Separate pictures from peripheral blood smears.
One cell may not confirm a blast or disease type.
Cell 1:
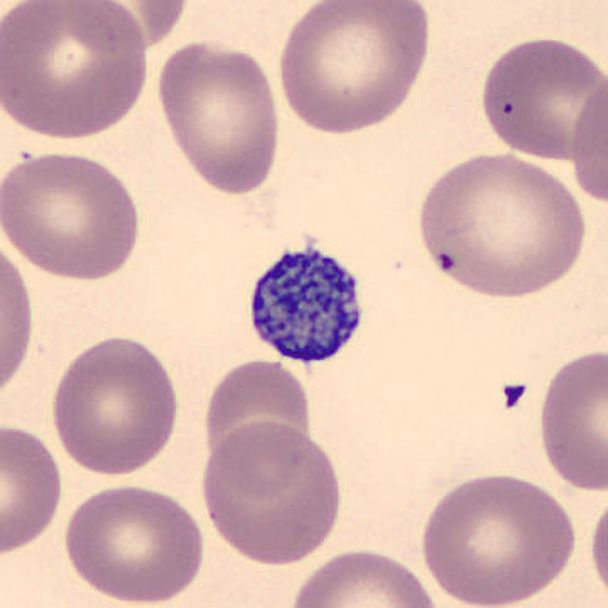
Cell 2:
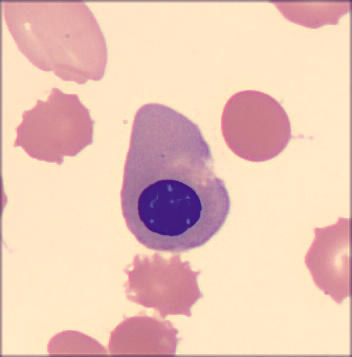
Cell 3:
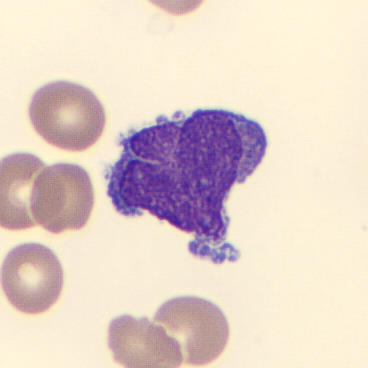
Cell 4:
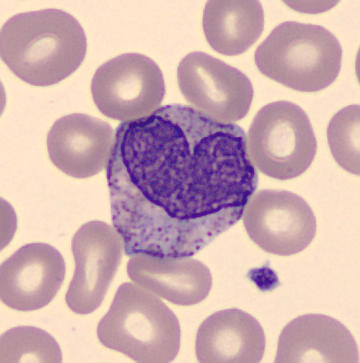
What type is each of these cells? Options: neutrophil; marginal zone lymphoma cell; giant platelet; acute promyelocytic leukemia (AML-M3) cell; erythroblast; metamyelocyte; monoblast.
Cell 1: giant platelet
Cell 2: erythroblast
Cell 3: acute promyelocytic leukemia (AML-M3) cell
Cell 4: metamyelocyte